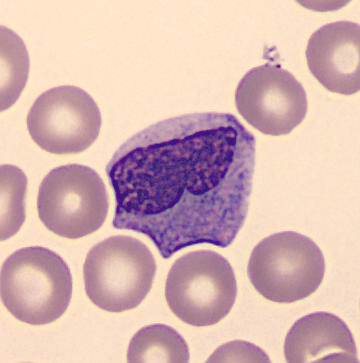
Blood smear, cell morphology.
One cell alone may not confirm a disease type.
Metamyelocyte.